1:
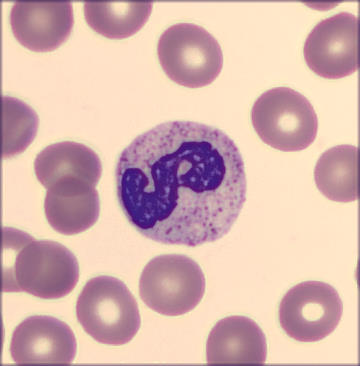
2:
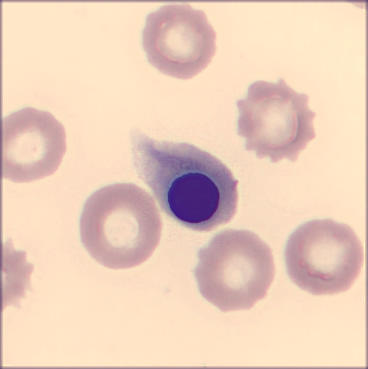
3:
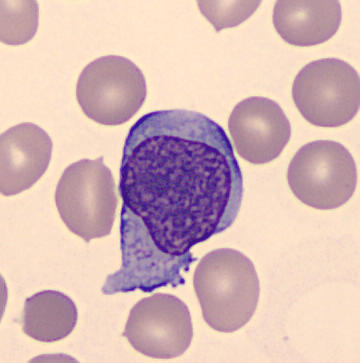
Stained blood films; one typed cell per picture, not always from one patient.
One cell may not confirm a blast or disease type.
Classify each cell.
1: neutrophil
2: erythroblast
3: hyperbasophilic/activated lymphocyte